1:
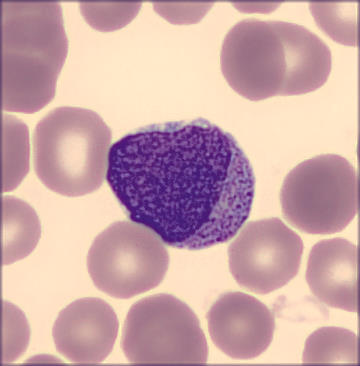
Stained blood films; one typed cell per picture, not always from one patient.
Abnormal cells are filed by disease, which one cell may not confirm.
Acute promyelocytic leukemia (AML-M3) cell.
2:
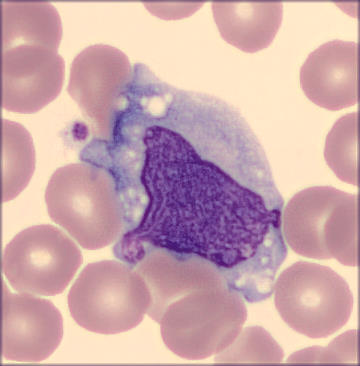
Monocyte.
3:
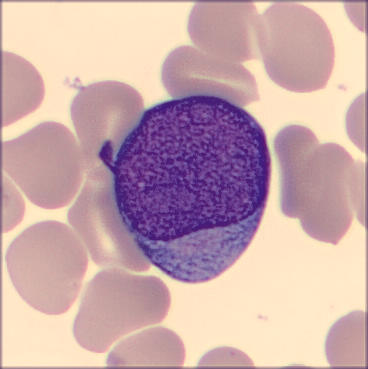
Myeloblast.
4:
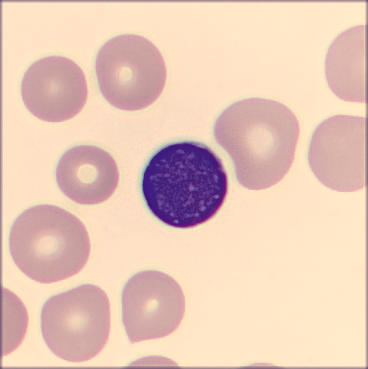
Lymphoblast.